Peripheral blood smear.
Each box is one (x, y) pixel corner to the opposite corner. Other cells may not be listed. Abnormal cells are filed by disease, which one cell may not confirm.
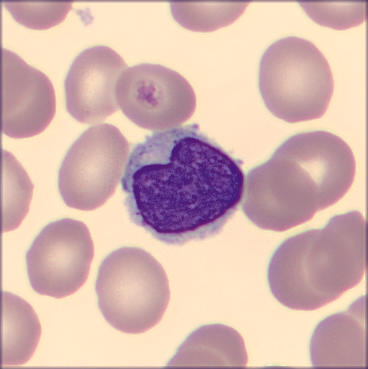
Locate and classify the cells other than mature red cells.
Lymphocyte: (121, 125) to (245, 246)